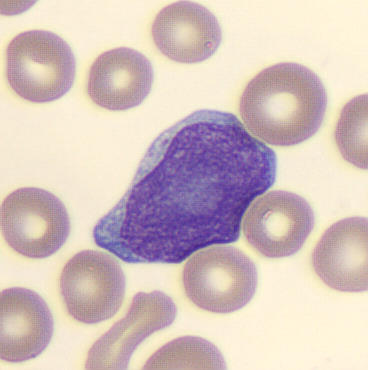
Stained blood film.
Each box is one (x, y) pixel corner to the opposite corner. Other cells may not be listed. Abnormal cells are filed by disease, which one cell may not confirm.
(90, 107) to (280, 267): myeloblast